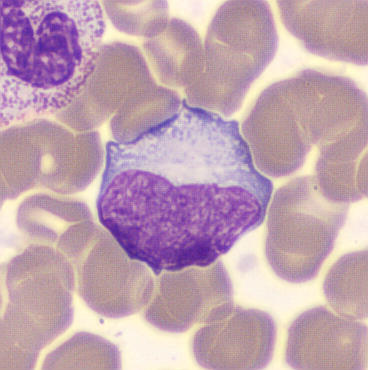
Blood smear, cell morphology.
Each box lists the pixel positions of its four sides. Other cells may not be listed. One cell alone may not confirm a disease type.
Hyperbasophilic/activated lymphocyte: left=94, top=100, right=271, bottom=275